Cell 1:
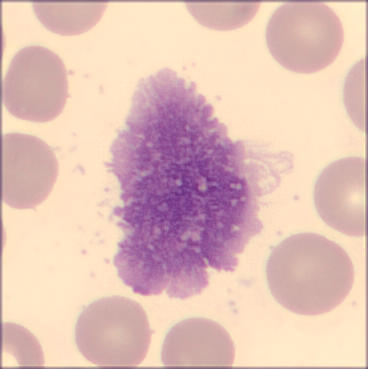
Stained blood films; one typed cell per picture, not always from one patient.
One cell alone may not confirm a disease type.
Lysed cell.
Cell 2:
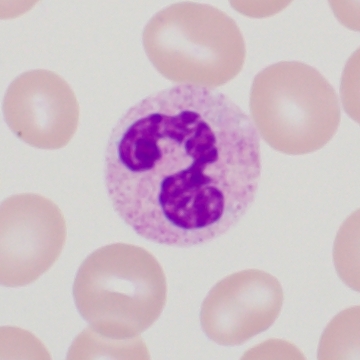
Neutrophil.
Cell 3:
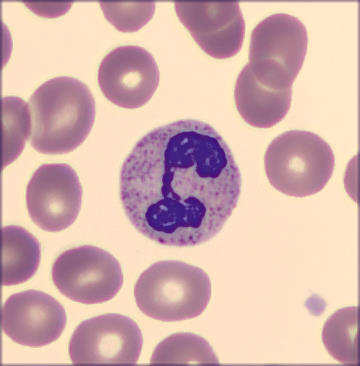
Neutrophil.